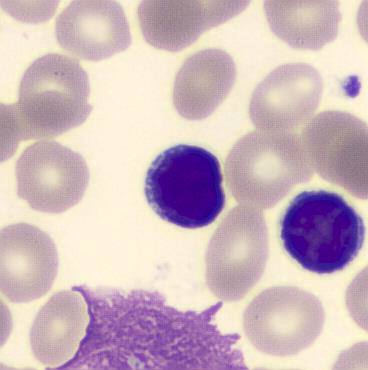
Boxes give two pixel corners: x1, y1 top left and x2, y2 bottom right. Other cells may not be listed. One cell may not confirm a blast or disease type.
Blood smear, cell morphology.
3 cells are marked: chronic lymphocytic leukemia cell (2) and lysed cell (1).
x1=30 y1=270 x2=265 y2=370: lysed cell
x1=139 y1=140 x2=227 y2=230: chronic lymphocytic leukemia cell
x1=276 y1=186 x2=366 y2=274: chronic lymphocytic leukemia cell